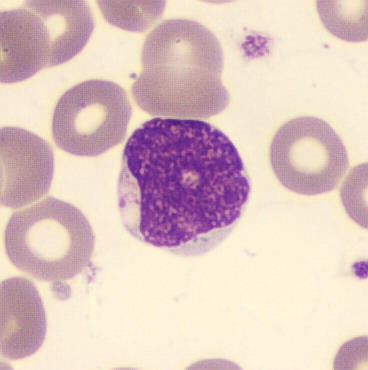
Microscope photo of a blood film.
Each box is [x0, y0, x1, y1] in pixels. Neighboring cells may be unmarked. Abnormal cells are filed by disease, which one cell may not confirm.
Myeloblast: [112, 115, 252, 259]